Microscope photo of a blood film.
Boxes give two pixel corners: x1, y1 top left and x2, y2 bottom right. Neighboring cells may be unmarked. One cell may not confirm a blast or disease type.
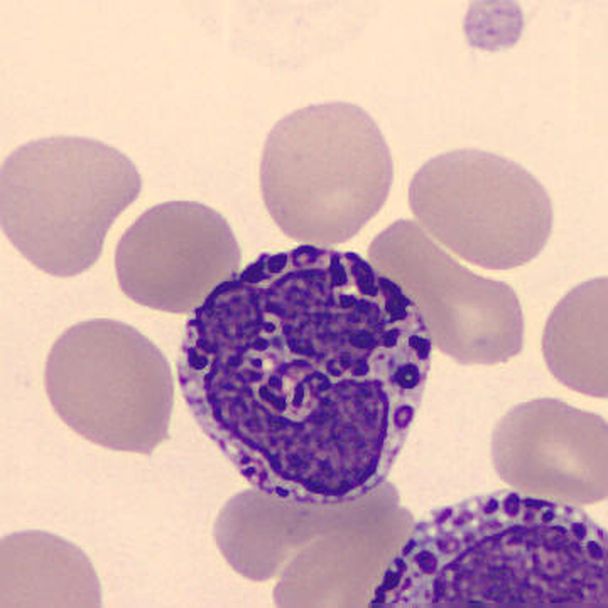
x1=172 y1=240 x2=432 y2=511: basophil